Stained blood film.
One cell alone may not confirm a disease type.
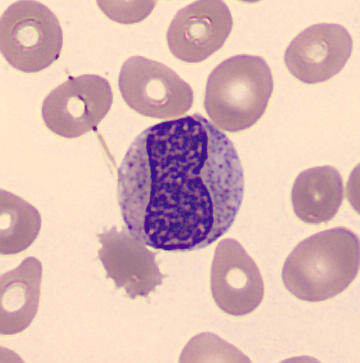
Metamyelocyte.